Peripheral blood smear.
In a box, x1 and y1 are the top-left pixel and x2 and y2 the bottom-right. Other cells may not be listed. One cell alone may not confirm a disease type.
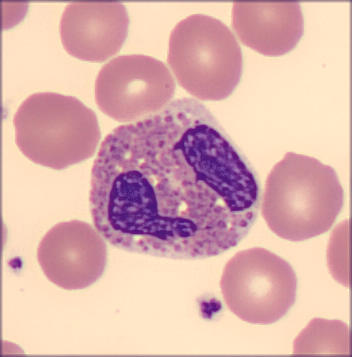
Eosinophil: x1=89 y1=97 x2=259 y2=263